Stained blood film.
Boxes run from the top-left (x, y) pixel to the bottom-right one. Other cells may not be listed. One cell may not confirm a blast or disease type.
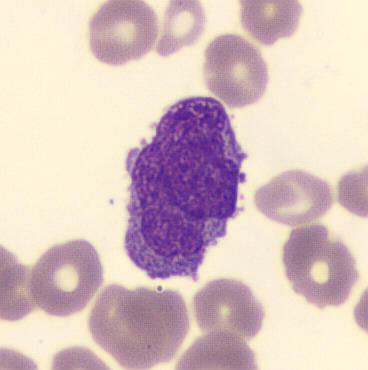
(122, 96) to (249, 279): acute promyelocytic leukemia (AML-M3) cell